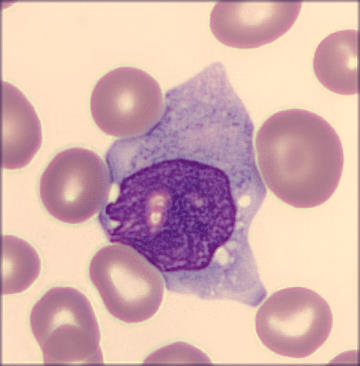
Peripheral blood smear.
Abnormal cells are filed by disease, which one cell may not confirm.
Cell type: monocyte.